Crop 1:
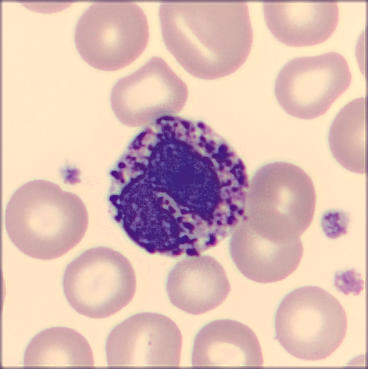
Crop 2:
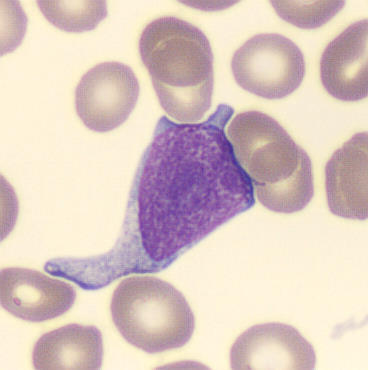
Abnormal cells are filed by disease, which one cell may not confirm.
Stained blood films; one typed cell per picture, not always from one patient.
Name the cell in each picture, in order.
Crop 1: basophil
Crop 2: hyperbasophilic/activated lymphocyte